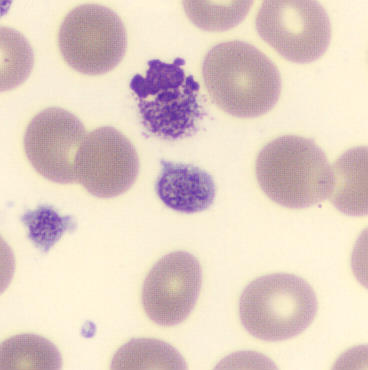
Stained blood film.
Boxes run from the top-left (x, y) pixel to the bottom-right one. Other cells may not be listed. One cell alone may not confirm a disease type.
(127, 55) to (206, 143): giant platelet